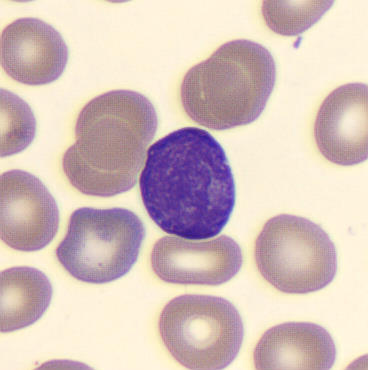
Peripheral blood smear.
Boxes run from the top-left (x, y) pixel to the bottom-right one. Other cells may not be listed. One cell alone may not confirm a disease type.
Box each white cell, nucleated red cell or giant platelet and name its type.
Lymphoblast: (138, 123) to (240, 240)